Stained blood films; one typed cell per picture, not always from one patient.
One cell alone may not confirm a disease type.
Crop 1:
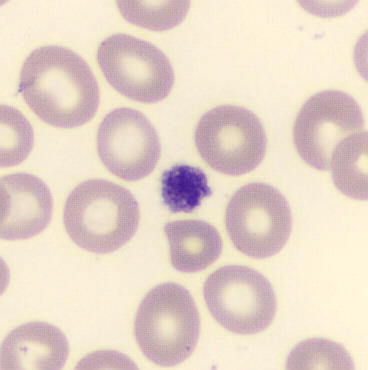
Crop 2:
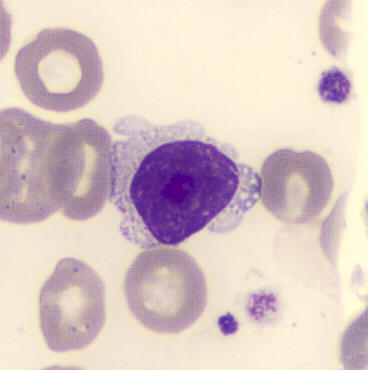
Crop 1: giant platelet
Crop 2: large granular lymphocyte